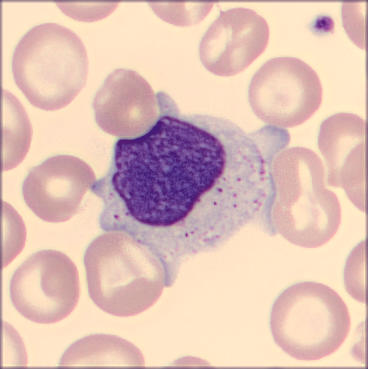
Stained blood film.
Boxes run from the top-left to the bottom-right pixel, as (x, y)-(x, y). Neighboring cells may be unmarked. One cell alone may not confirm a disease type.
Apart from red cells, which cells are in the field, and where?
Large granular lymphocyte: (96, 107)-(264, 276)